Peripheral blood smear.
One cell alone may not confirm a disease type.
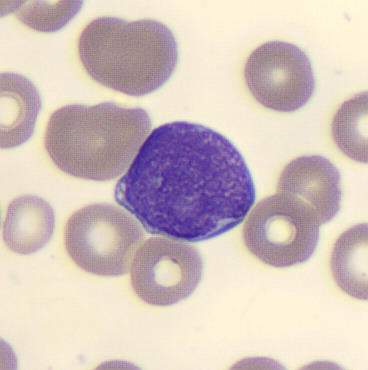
This is an undifferentiated blast.